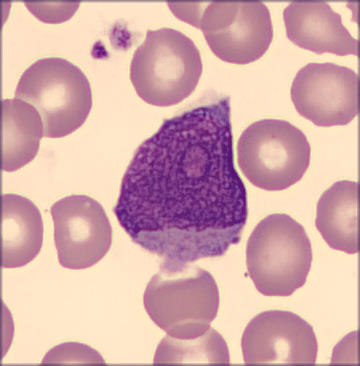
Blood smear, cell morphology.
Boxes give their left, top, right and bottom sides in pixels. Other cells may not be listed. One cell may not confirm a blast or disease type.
Mantle cell lymphoma cell: left=112, top=89, right=250, bottom=269